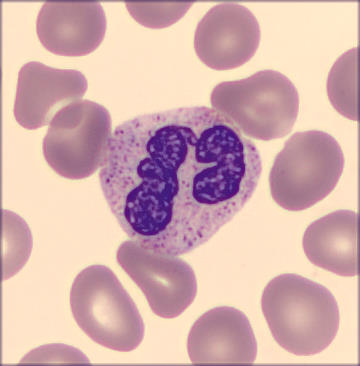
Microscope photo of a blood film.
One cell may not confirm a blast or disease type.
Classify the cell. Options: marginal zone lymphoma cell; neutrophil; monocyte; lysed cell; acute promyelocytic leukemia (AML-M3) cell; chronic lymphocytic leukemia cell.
The cell is a neutrophil.